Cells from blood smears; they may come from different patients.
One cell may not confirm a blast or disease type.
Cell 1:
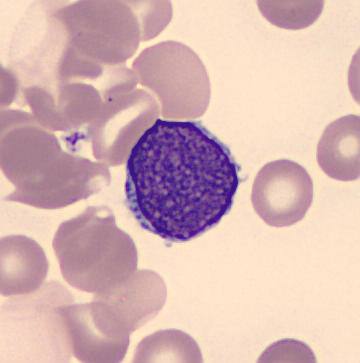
Lymphoblast.
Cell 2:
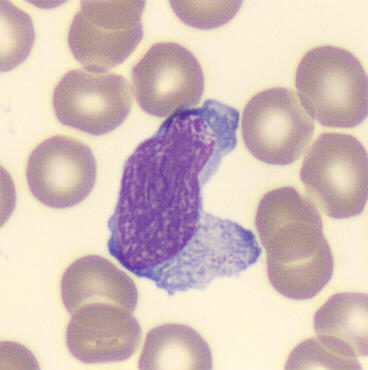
Large granular lymphocyte.
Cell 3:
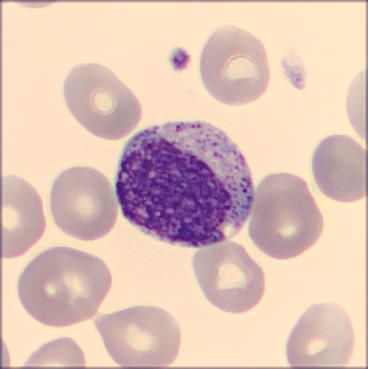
Myelocyte.
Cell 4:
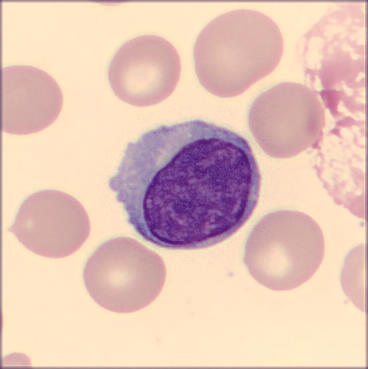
Hyperbasophilic/activated lymphocyte.